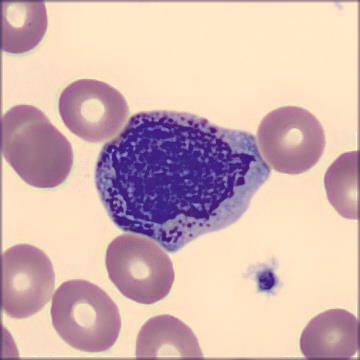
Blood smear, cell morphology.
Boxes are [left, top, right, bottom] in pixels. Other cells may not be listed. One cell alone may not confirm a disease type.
[93, 105, 271, 252]: acute promyelocytic leukemia (AML-M3) cell